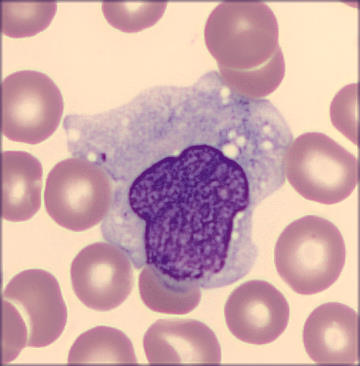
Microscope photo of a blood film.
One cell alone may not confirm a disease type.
This is a monocyte.